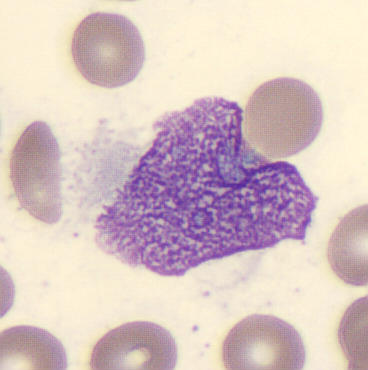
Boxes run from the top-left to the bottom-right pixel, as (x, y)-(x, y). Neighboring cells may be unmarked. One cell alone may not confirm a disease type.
Stained blood film.
Lysed cell: (95, 93)-(316, 287)